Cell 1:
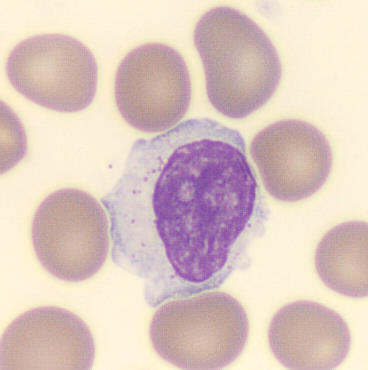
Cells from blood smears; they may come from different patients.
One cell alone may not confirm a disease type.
Large granular lymphocyte.
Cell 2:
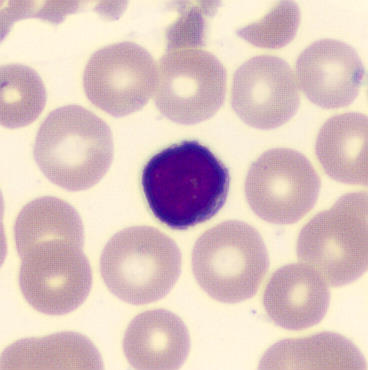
Follicular lymphoma cell.
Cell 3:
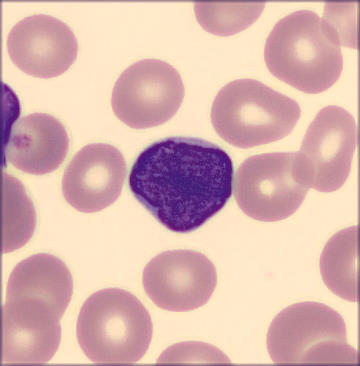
Follicular lymphoma cell.